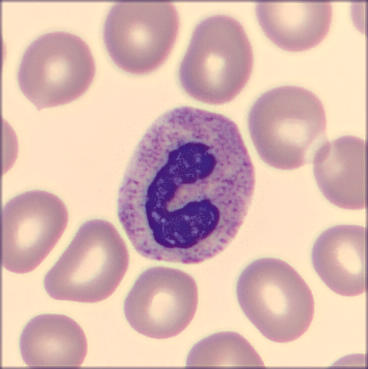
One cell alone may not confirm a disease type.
Microscope photo of a blood film.
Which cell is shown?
Neutrophil.